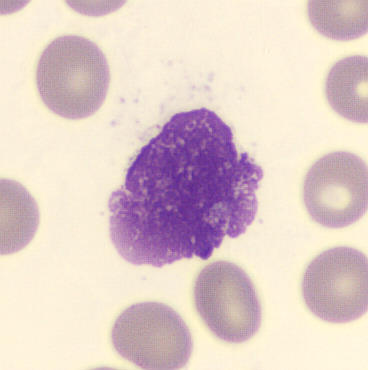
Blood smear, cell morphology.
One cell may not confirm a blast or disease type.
Classified as a lysed cell.